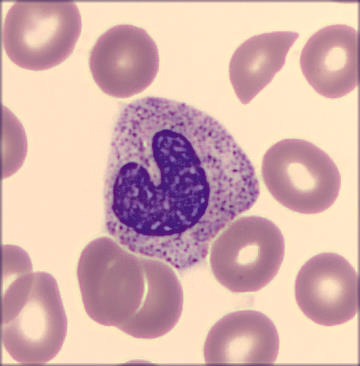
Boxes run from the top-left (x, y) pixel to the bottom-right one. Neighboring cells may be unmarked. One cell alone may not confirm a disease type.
Peripheral blood smear.
Neutrophil: (99, 95) to (256, 272)